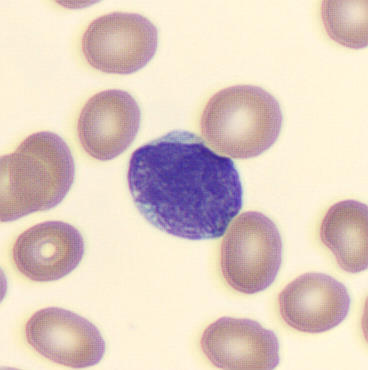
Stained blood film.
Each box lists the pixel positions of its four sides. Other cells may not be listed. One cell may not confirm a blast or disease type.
left=124, top=126, right=246, bottom=242: lymphoblast